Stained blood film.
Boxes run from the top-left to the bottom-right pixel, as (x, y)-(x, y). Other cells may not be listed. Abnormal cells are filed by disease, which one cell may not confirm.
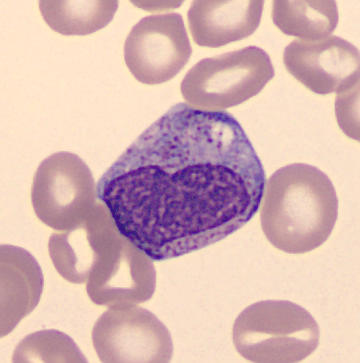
Myelocyte: (96, 101)-(268, 262)